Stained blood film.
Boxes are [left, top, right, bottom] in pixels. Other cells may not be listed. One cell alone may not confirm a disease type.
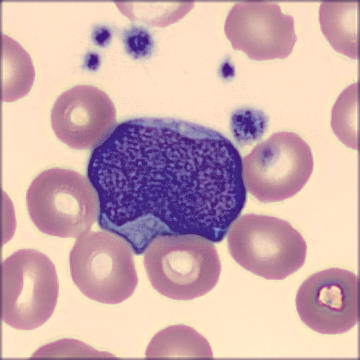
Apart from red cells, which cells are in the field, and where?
Myeloblast: [85, 114, 246, 254]